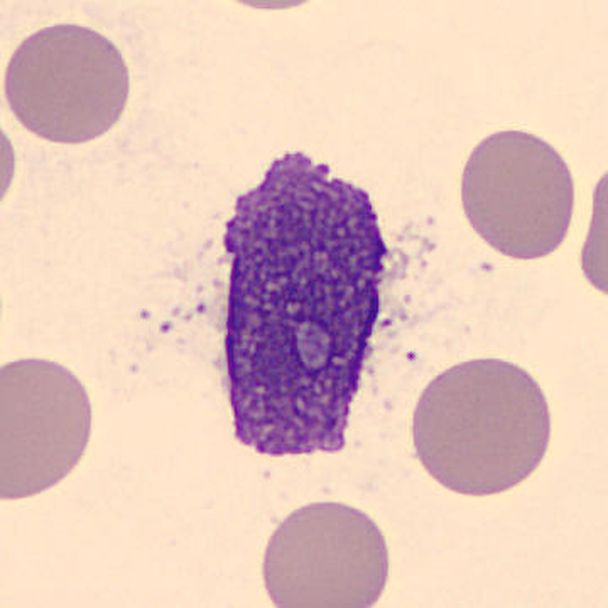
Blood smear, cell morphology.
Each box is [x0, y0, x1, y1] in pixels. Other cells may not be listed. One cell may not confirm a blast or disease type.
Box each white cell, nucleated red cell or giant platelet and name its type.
Lysed cell: [219, 148, 392, 463]